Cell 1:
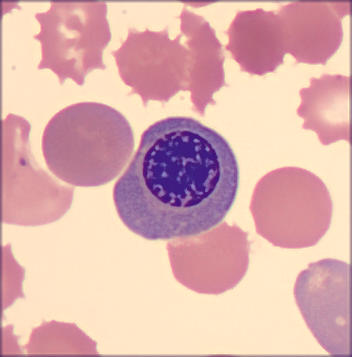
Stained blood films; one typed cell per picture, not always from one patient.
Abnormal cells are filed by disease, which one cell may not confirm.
Erythroblast.
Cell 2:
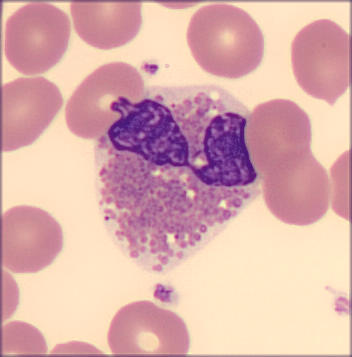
Eosinophil.
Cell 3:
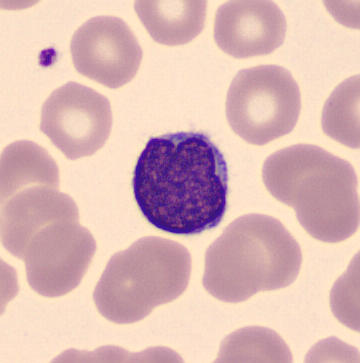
Marginal zone lymphoma cell.
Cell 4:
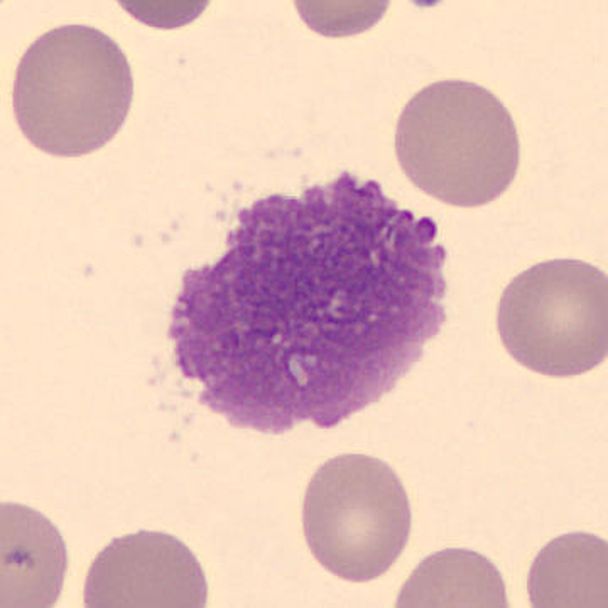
Lysed cell.